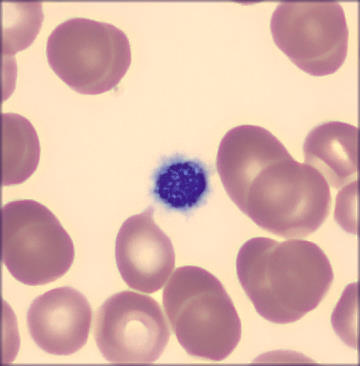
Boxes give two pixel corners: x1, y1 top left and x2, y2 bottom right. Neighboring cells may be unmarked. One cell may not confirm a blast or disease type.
Stained blood film.
x1=146 y1=153 x2=212 y2=213: giant platelet